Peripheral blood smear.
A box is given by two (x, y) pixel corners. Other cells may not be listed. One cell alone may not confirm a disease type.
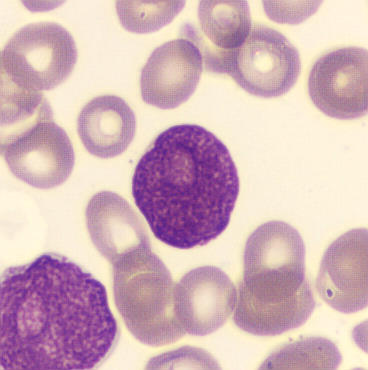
(0, 246)-(120, 370): lymphoblast
(129, 119)-(244, 251): lymphoblast